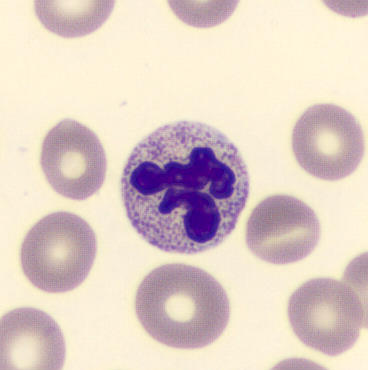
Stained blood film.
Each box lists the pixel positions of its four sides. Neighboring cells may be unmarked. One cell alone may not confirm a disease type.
Neutrophil: left=118, top=118, right=253, bottom=258